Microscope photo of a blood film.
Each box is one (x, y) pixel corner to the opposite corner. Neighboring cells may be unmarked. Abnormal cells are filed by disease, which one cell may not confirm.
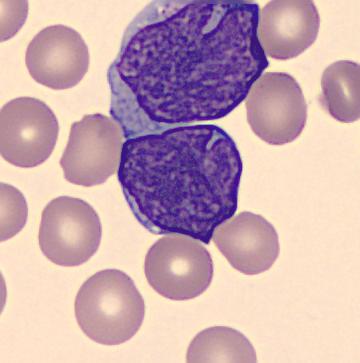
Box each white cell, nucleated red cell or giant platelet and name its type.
Lymphoblast: (105, 0) to (267, 189)
Lymphoblast: (115, 122) to (243, 243)